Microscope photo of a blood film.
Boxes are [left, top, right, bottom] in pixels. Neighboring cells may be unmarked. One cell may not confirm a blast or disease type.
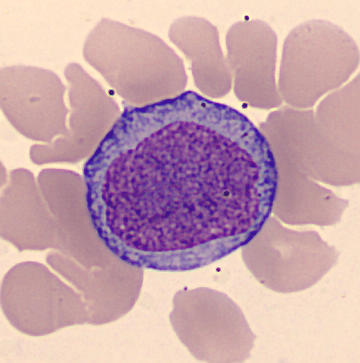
Monoblast: [83, 87, 280, 275]